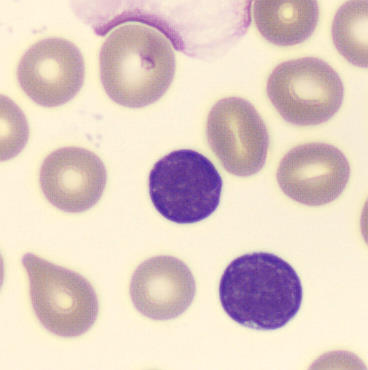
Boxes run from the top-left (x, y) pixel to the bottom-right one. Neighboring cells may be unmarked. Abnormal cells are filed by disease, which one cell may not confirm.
Stained blood film.
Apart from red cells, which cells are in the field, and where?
Follicular lymphoma cell: (145, 146) to (225, 225)
Follicular lymphoma cell: (217, 247) to (304, 331)